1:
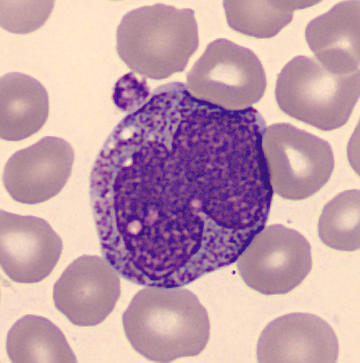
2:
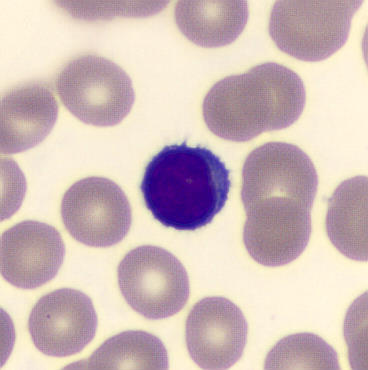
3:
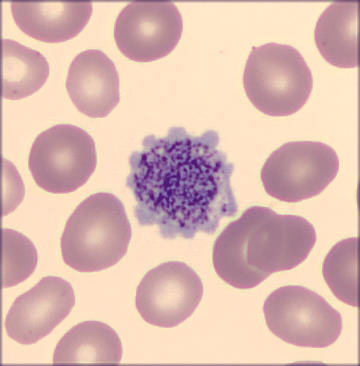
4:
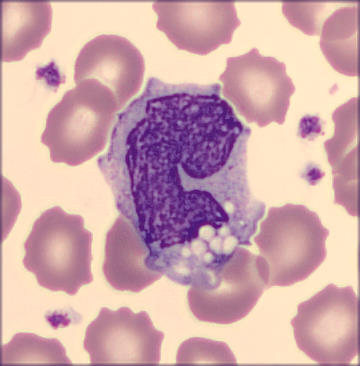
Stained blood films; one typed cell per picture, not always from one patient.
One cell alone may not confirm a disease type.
1: promyelocyte
2: lymphocyte
3: giant platelet
4: monocyte